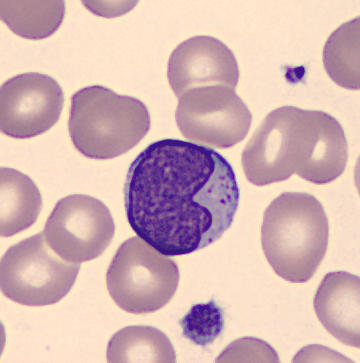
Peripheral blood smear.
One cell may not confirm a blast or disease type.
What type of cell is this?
Large granular lymphocyte.